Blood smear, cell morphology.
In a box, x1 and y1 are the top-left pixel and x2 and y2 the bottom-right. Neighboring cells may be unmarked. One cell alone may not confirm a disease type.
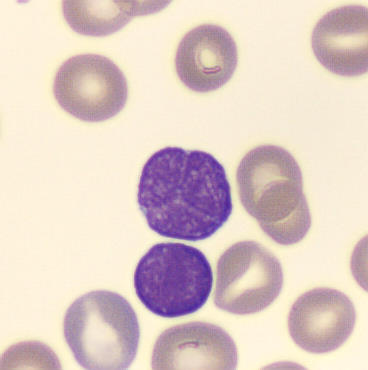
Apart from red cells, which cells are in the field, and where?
Follicular lymphoma cell: x1=131 y1=240 x2=215 y2=317
Follicular lymphoma cell: x1=133 y1=143 x2=233 y2=242